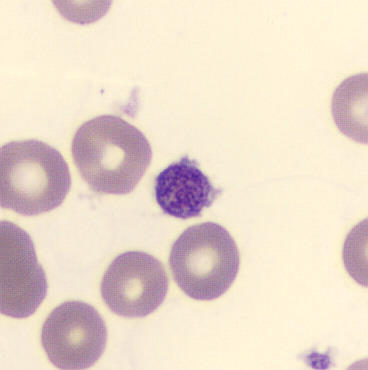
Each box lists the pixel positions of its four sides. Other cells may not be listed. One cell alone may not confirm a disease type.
Microscope photo of a blood film.
Giant platelet: left=136, top=145, right=228, bottom=227